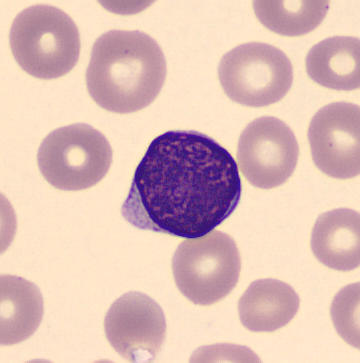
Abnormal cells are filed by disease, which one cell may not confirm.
Peripheral blood smear.
Classified as a lymphoblast.